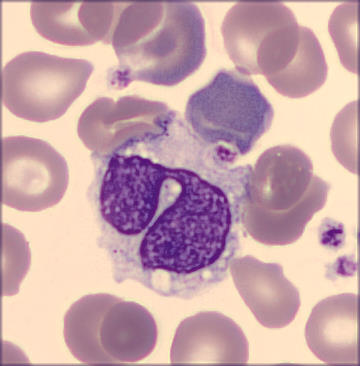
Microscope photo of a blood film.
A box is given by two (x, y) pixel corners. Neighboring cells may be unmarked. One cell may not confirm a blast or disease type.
Monocyte: (87, 110)-(243, 297)